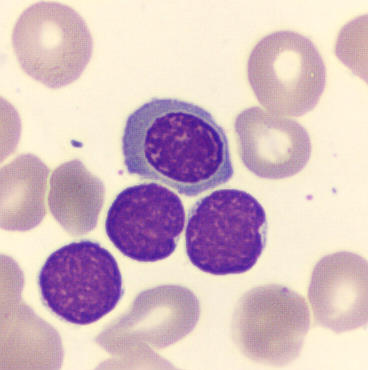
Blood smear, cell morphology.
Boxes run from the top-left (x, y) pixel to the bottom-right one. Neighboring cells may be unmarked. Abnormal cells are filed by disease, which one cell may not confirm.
(7, 227) to (138, 346): follicular lymphoma cell
(101, 84) to (241, 183): erythroblast
(173, 179) to (287, 282): follicular lymphoma cell
3 cells are marked: follicular lymphoma cell (2) and erythroblast (1).